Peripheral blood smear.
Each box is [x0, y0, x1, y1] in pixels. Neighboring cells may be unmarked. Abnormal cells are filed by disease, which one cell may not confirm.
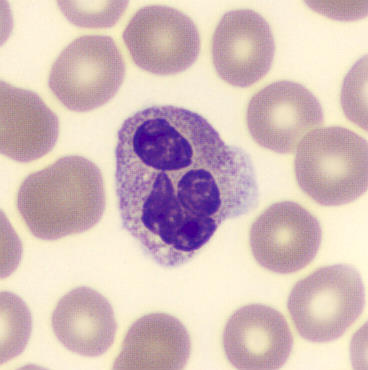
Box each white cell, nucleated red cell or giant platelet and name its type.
Neutrophil: [112, 102, 257, 270]